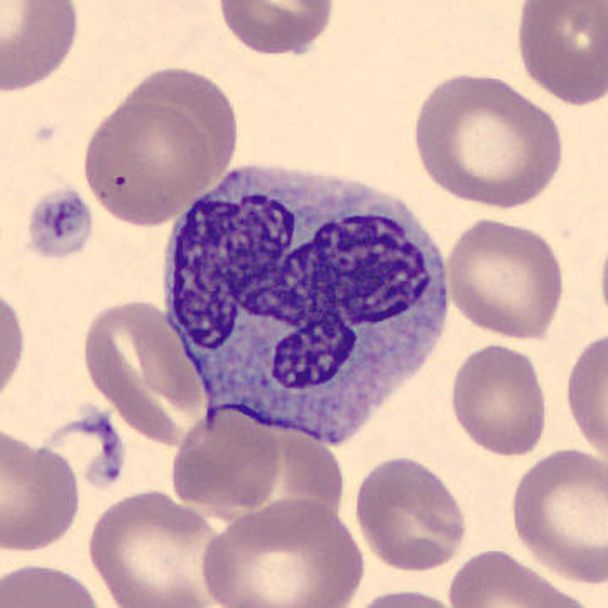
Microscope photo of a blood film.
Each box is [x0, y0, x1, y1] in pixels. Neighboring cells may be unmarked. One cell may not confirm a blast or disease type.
[161, 163, 454, 447]: monocyte